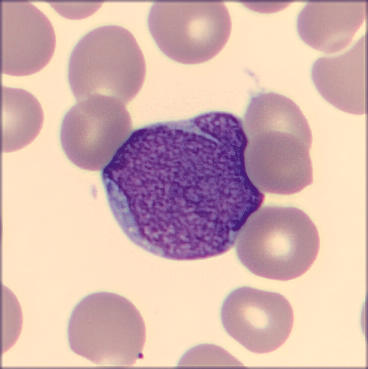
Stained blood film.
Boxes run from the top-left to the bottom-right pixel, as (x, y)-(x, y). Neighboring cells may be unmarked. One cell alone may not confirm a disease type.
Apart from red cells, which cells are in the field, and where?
Myeloblast: (99, 111)-(262, 263)